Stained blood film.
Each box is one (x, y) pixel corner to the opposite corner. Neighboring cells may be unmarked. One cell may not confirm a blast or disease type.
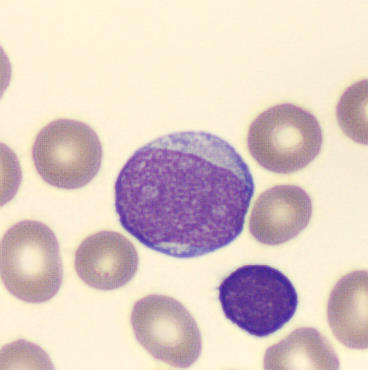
Undifferentiated blast: (110, 126) to (256, 260)
Undifferentiated blast: (216, 262) to (300, 337)